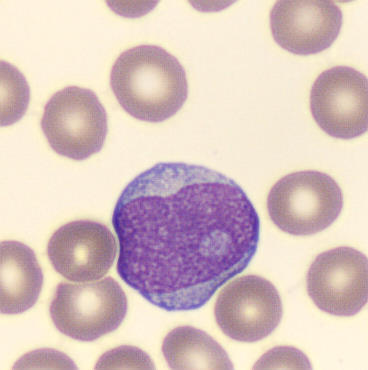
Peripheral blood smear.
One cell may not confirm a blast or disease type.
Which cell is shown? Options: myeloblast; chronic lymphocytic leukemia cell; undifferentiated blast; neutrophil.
This is an undifferentiated blast.